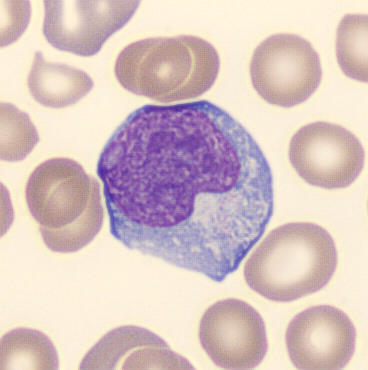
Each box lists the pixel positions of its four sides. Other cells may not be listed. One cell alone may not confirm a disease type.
Peripheral blood smear.
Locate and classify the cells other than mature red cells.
Hyperbasophilic/activated lymphocyte: left=91, top=91, right=274, bottom=288